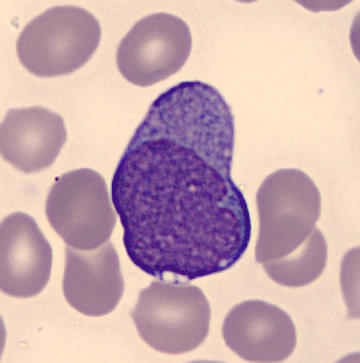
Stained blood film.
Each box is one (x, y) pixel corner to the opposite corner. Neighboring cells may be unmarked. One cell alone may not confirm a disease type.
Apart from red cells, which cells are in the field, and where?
Myeloblast: (108, 78) to (251, 283)